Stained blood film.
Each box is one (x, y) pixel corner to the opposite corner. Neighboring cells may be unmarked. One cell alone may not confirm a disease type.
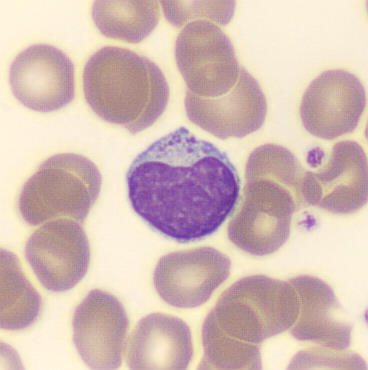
Large granular lymphocyte: (124, 125) to (242, 244)